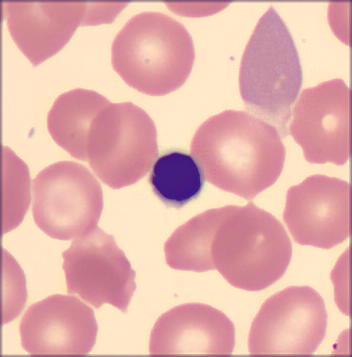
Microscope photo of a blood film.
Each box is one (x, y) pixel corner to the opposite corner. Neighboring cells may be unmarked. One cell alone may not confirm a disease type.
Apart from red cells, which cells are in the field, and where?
Erythroblast: (148, 151) to (205, 206)